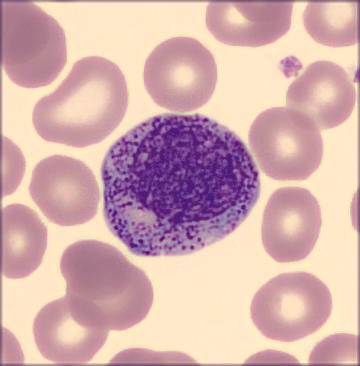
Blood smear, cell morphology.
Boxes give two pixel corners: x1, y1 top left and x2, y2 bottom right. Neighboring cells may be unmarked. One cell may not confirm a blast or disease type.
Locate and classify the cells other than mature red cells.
Promyelocyte: x1=99 y1=111 x2=261 y2=258